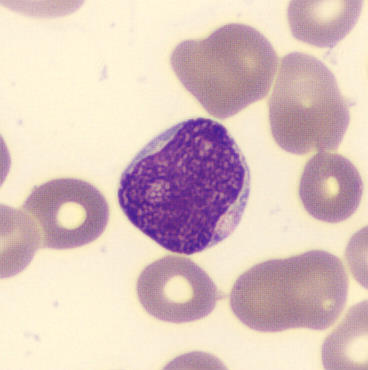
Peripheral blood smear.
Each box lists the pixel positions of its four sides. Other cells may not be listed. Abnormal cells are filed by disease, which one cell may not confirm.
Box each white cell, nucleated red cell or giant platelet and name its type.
Myeloblast: left=115, top=116, right=254, bottom=256